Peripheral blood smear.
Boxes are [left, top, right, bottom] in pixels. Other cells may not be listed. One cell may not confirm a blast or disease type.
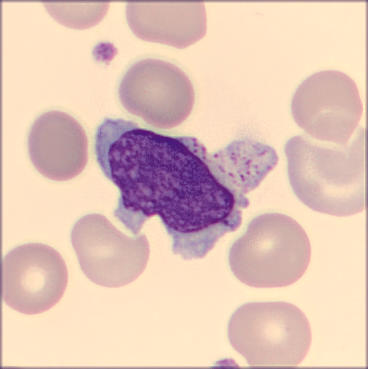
Large granular lymphocyte: [93, 120, 263, 260]